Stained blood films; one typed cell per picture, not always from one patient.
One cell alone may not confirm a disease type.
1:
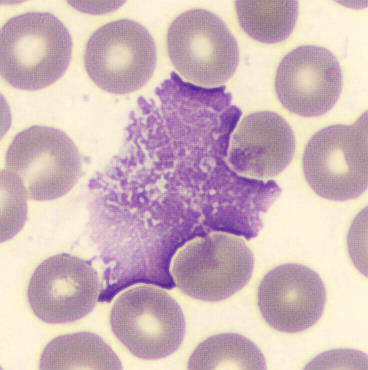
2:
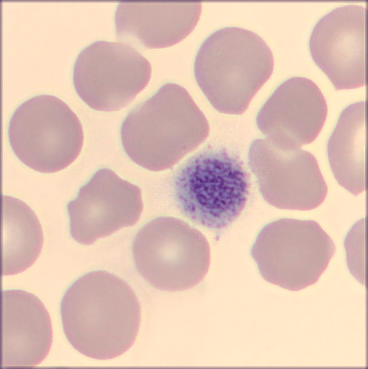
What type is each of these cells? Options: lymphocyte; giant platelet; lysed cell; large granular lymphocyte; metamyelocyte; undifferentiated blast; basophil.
1: lysed cell
2: giant platelet